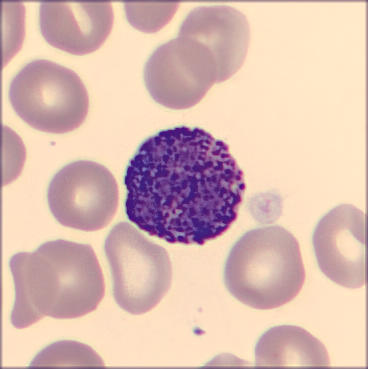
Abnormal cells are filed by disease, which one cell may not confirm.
Peripheral blood smear.
This is a basophil.